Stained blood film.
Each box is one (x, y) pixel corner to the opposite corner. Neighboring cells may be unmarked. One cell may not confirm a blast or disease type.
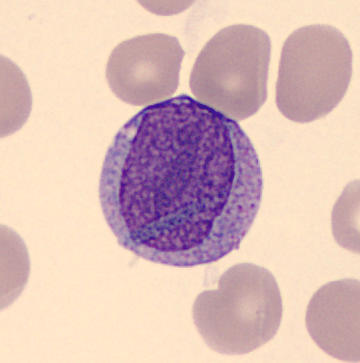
Monoblast: (95, 94) to (265, 270)